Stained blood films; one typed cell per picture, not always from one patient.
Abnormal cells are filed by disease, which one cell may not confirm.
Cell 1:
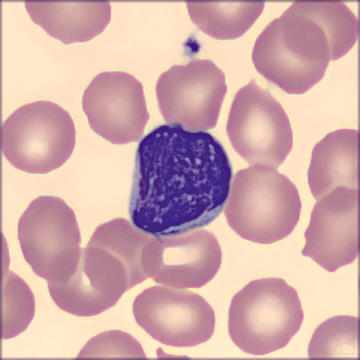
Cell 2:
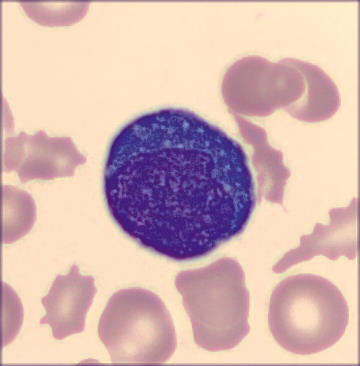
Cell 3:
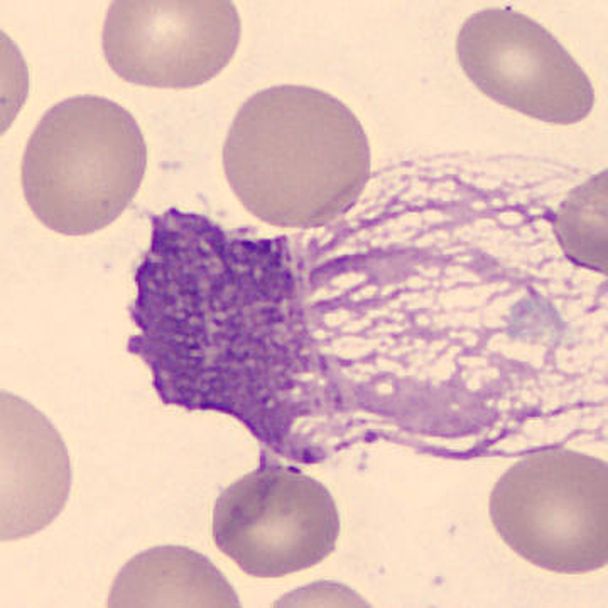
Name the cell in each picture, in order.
Cell 1: chronic lymphocytic leukemia cell
Cell 2: hyperbasophilic/activated lymphocyte
Cell 3: lysed cell